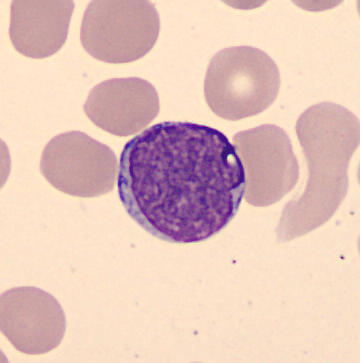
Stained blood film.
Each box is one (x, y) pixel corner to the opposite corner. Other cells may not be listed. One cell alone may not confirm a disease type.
(116, 118) to (246, 246): mantle cell lymphoma cell